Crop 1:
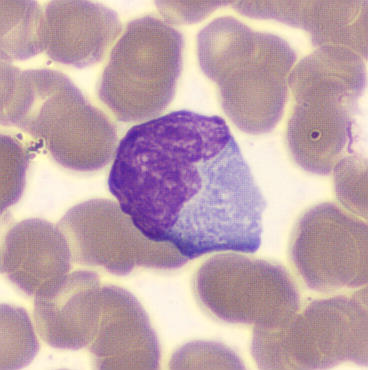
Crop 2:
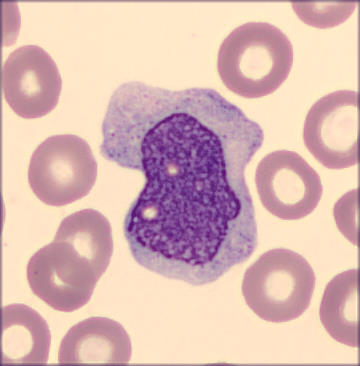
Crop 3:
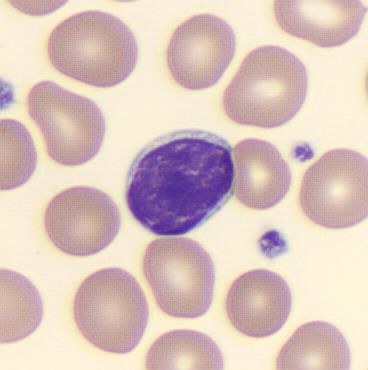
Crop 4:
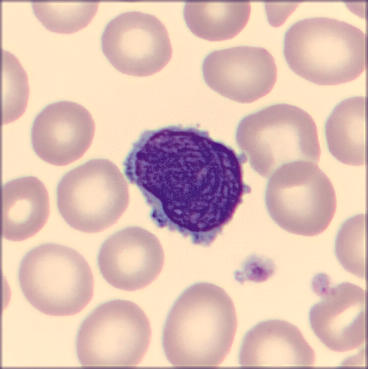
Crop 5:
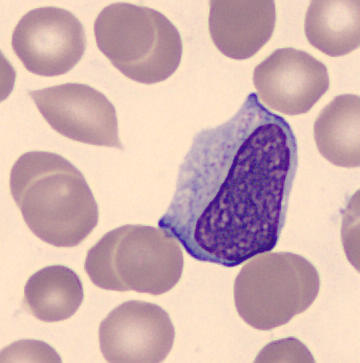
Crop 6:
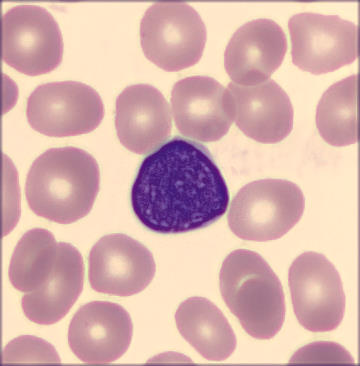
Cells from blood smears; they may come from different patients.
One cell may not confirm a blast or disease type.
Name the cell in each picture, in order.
Crop 1: hyperbasophilic/activated lymphocyte
Crop 2: monocyte
Crop 3: chronic lymphocytic leukemia cell
Crop 4: Sézary cell
Crop 5: hyperbasophilic/activated lymphocyte
Crop 6: lymphoblast